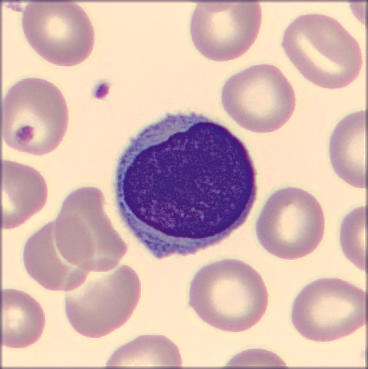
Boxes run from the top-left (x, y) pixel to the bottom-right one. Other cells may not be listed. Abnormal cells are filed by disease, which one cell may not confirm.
Peripheral blood smear.
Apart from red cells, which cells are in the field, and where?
Sézary cell: (113, 107) to (258, 258)